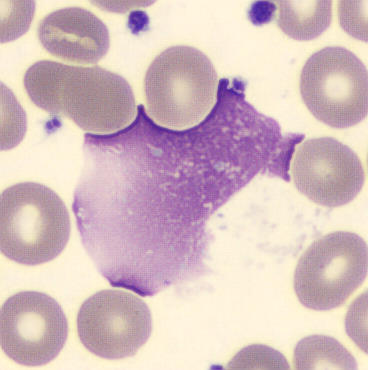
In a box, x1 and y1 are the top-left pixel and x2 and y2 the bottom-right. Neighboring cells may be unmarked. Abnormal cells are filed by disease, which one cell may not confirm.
Blood smear, cell morphology.
Lysed cell: x1=74 y1=87 x2=278 y2=298